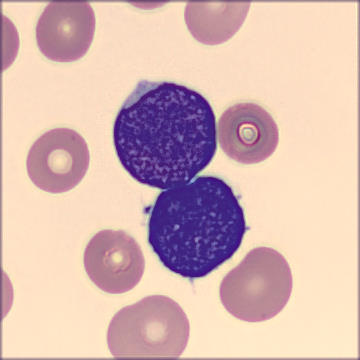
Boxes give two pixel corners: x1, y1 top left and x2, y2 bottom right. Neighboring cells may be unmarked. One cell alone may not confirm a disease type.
Peripheral blood smear.
Lymphoblast: x1=111 y1=77 x2=217 y2=189
Lymphoblast: x1=145 y1=173 x2=247 y2=279